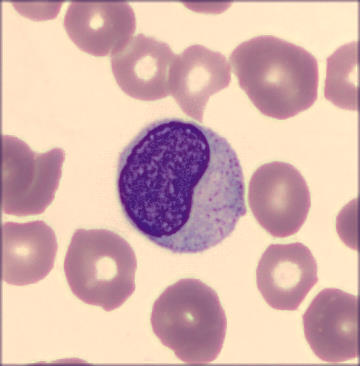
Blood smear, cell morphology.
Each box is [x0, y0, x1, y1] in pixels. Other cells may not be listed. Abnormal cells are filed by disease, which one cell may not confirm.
Large granular lymphocyte: [112, 118, 246, 257]